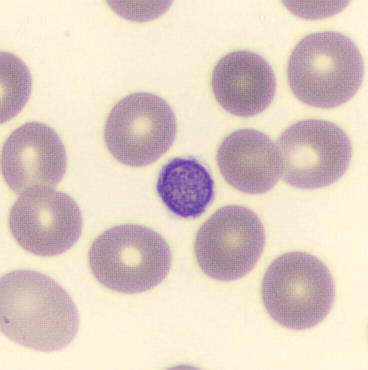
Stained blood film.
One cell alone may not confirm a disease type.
Giant platelet.